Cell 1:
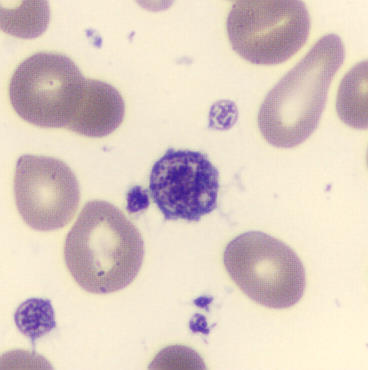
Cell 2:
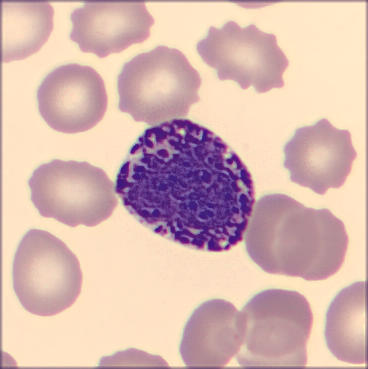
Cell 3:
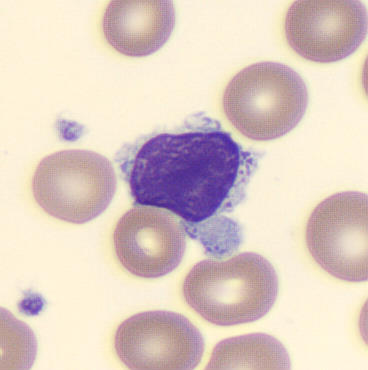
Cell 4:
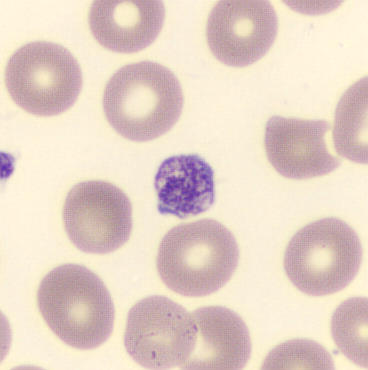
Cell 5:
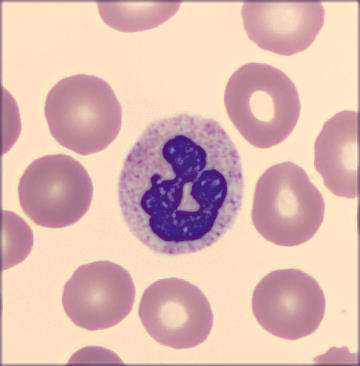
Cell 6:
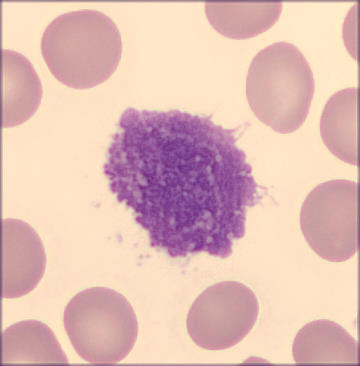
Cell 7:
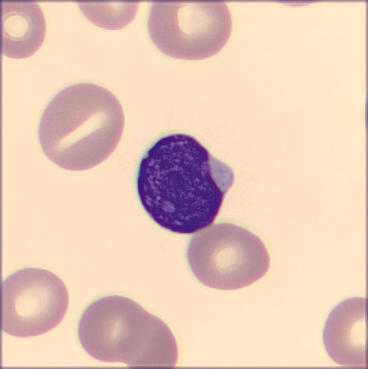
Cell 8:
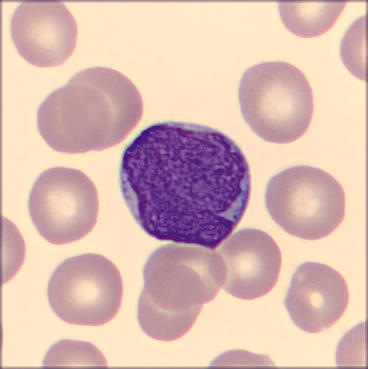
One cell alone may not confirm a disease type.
Stained blood films; one typed cell per picture, not always from one patient.
Cell 1: giant platelet
Cell 2: basophil
Cell 3: large granular lymphocyte
Cell 4: giant platelet
Cell 5: neutrophil
Cell 6: lysed cell
Cell 7: lymphocyte
Cell 8: undifferentiated blast